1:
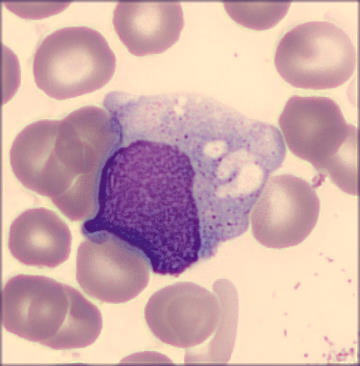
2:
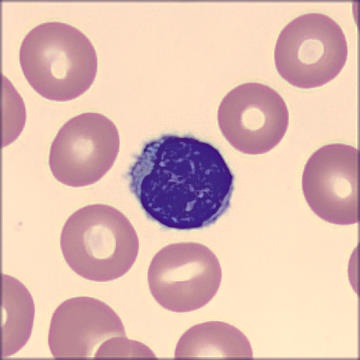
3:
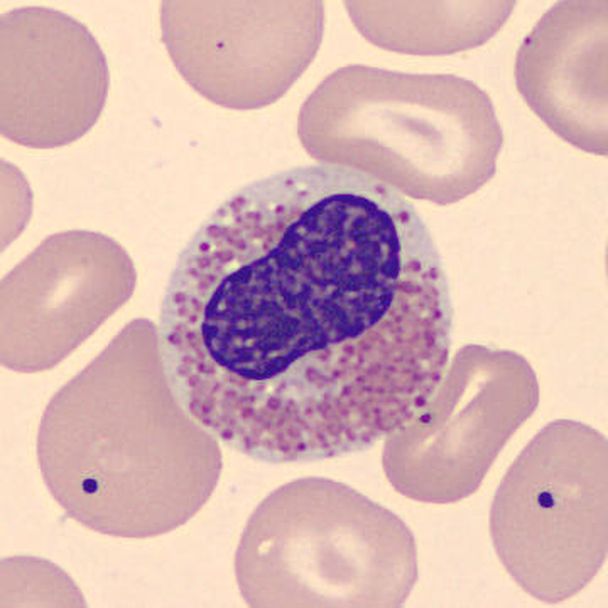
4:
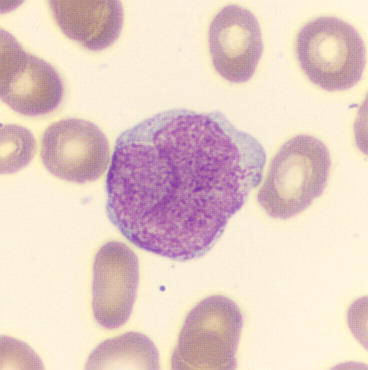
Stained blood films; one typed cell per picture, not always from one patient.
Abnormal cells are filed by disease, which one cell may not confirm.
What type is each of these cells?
1: monocyte
2: chronic lymphocytic leukemia cell
3: eosinophil
4: acute promyelocytic leukemia (AML-M3) cell